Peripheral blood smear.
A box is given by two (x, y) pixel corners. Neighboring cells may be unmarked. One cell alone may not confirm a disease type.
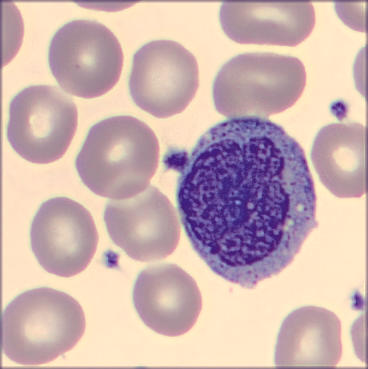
(175, 116)-(317, 288): monocyte